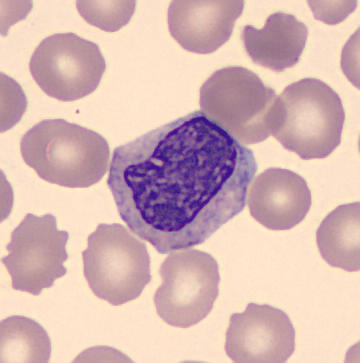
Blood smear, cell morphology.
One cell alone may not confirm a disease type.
The cell is a myelocyte.